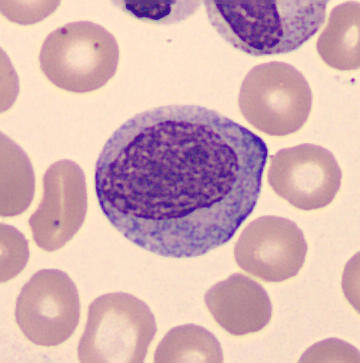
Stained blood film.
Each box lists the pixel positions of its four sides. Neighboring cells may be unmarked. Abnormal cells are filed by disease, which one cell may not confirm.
Hyperbasophilic/activated lymphocyte: left=92, top=99, right=264, bottom=261